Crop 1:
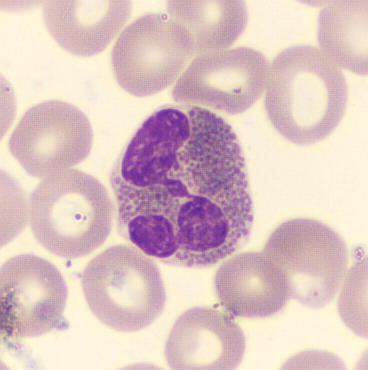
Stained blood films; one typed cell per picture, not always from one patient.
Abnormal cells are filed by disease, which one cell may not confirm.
Eosinophil.
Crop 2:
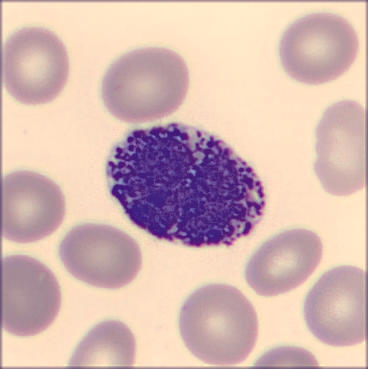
Basophil.